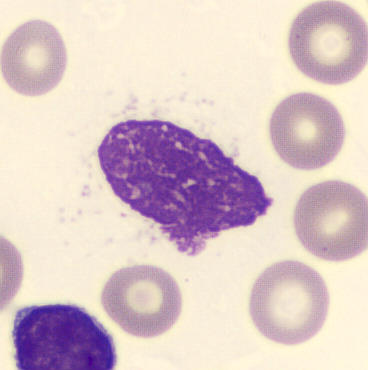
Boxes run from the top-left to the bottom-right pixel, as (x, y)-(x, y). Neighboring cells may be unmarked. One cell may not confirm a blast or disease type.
Peripheral blood smear.
Lysed cell: (95, 115)-(268, 258)